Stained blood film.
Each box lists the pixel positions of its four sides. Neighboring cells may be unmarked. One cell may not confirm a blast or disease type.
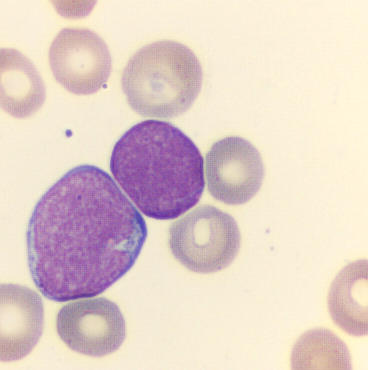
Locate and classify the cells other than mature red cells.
Lymphoblast: left=22, top=162, right=149, bottom=303
Lymphoblast: left=108, top=117, right=206, bottom=221